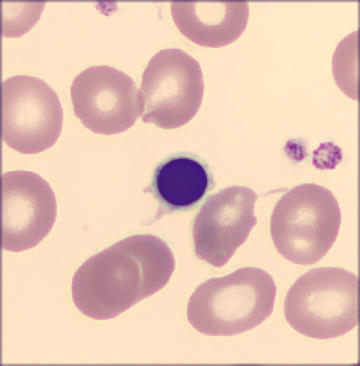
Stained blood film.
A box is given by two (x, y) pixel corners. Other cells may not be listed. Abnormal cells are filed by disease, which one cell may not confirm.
Erythroblast: (150, 153)-(210, 208)